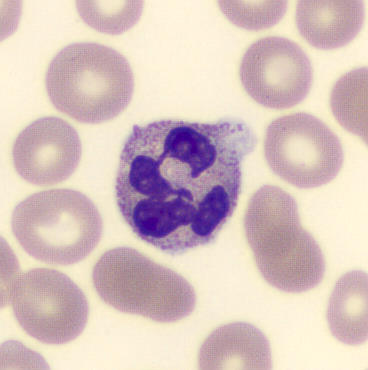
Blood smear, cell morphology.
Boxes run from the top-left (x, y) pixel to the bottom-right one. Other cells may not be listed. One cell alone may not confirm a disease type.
Neutrophil: (112, 114) to (249, 257)